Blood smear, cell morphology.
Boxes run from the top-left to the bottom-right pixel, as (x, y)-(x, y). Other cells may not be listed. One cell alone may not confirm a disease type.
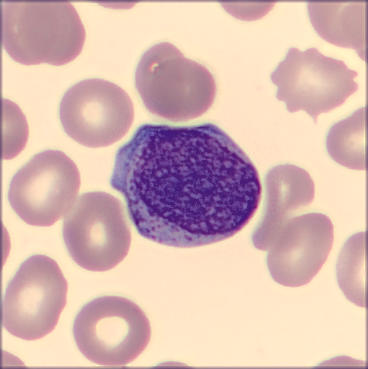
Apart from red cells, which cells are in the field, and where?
Myeloblast: (109, 121)-(262, 250)